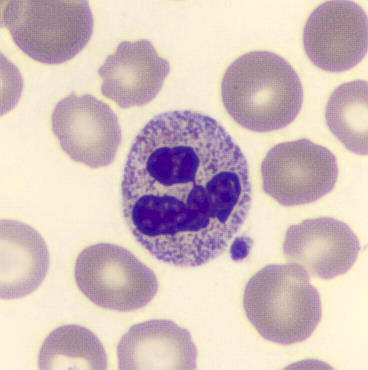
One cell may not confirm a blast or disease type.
Microscope photo of a blood film.
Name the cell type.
The cell is a neutrophil.